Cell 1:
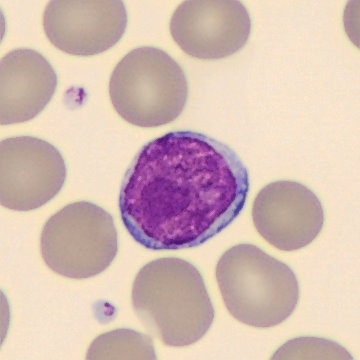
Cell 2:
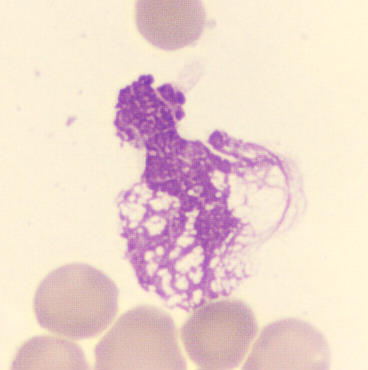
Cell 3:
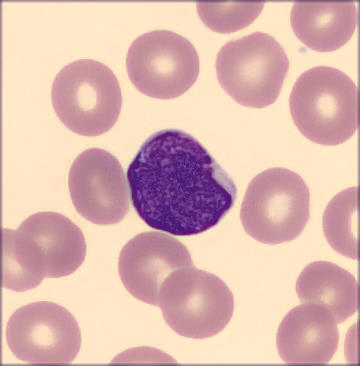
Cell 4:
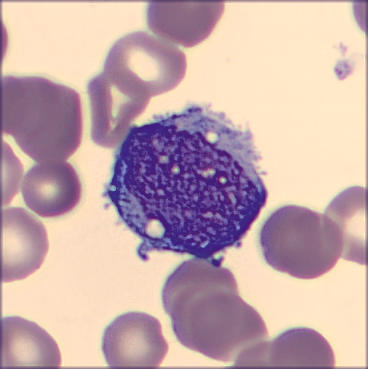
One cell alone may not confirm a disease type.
Separate pictures from peripheral blood smears.
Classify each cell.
Cell 1: chronic lymphocytic leukemia cell
Cell 2: lysed cell
Cell 3: follicular lymphoma cell
Cell 4: lymphoblast